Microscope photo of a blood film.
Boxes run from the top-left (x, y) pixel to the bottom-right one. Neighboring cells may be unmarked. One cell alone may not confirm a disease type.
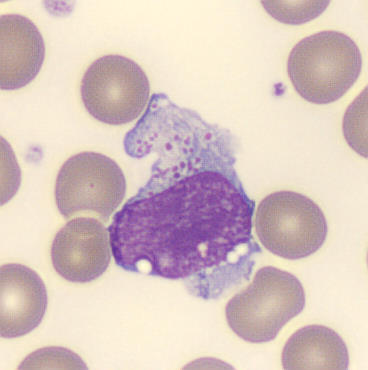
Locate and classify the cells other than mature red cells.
Large granular lymphocyte: (102, 89) to (261, 305)